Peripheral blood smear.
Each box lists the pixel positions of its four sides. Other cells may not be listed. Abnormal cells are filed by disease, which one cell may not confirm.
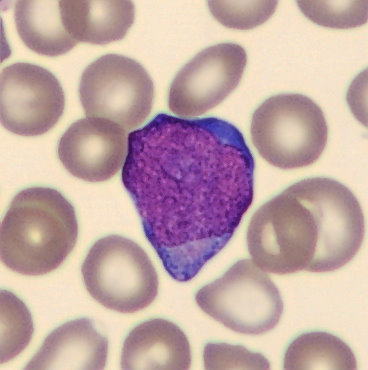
Undifferentiated blast: left=117, top=107, right=258, bottom=284